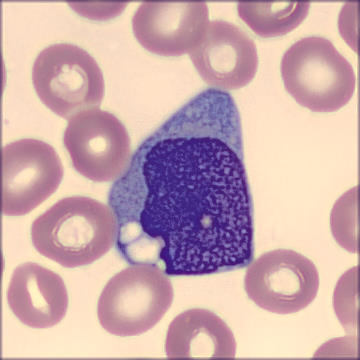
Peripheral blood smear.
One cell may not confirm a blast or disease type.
Cell type: myeloblast.